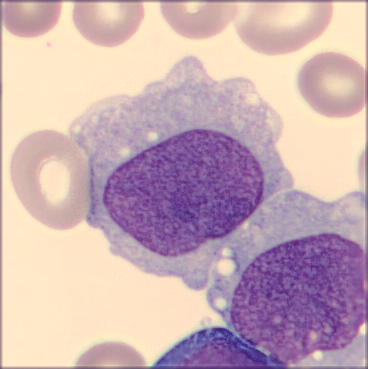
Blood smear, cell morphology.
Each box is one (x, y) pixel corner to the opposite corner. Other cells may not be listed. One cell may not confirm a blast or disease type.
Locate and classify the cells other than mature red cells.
Monoblast: (75, 58) to (291, 285)
Monoblast: (173, 186) to (350, 353)